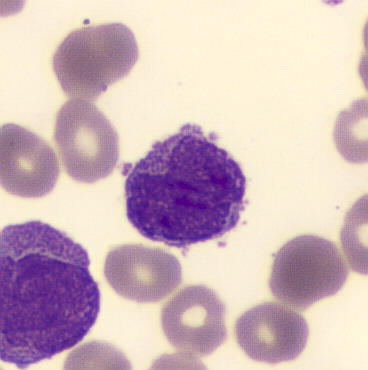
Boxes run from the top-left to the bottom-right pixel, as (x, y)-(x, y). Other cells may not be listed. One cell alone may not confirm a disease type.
Blood smear, cell morphology.
Acute promyelocytic leukemia (AML-M3) cell: (1, 212)-(95, 366)
Acute promyelocytic leukemia (AML-M3) cell: (122, 122)-(250, 249)